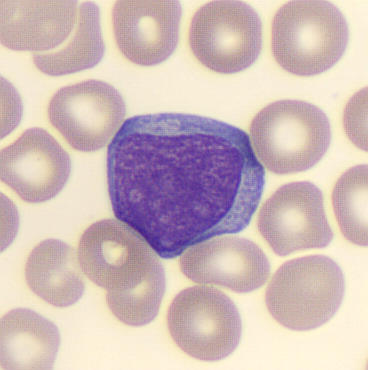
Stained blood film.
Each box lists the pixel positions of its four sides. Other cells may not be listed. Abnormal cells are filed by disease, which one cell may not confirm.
Undifferentiated blast: left=104, top=105, right=267, bottom=258